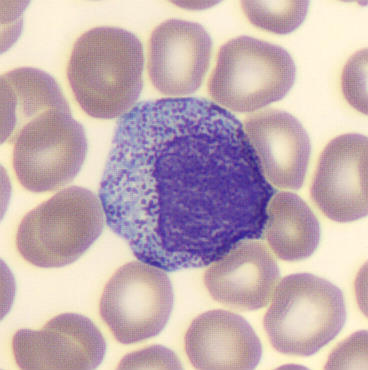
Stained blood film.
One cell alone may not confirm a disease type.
The cell is a promyelocyte.